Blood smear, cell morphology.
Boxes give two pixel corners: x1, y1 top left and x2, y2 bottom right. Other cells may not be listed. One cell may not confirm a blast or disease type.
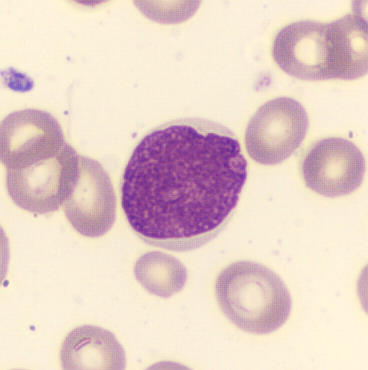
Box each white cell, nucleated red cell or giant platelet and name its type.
Lymphoblast: x1=120 y1=114 x2=248 y2=253